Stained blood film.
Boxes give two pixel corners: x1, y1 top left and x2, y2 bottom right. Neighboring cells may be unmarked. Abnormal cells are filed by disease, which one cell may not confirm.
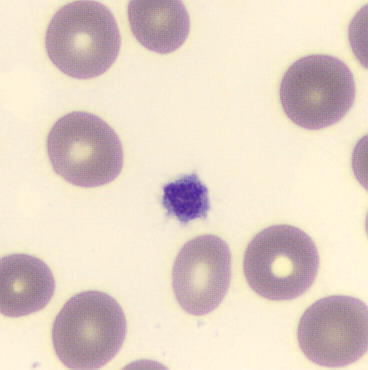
x1=155 y1=166 x2=218 y2=219: giant platelet